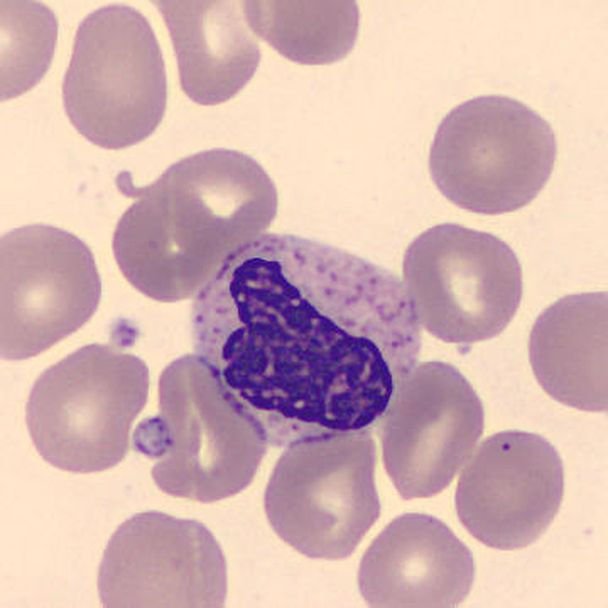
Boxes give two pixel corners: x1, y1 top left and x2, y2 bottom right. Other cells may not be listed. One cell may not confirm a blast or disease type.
Stained blood film.
x1=188 y1=230 x2=421 y2=452: metamyelocyte